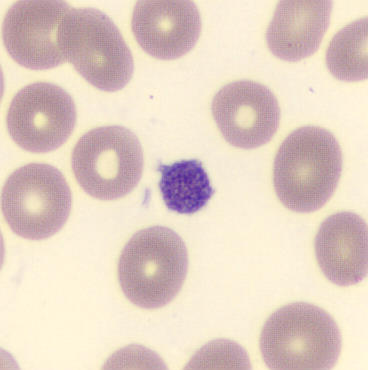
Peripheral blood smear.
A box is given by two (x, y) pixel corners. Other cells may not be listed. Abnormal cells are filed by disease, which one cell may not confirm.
Giant platelet: (156, 157)-(215, 216)